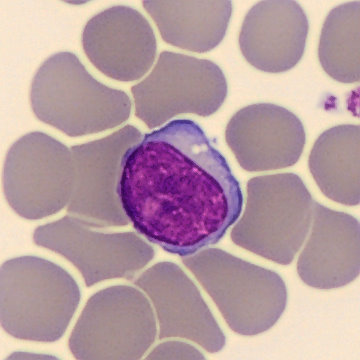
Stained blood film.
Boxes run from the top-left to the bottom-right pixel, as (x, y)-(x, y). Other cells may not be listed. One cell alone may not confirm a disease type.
(117, 117)-(243, 258): hyperbasophilic/activated lymphocyte